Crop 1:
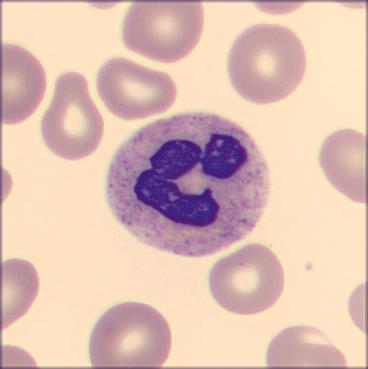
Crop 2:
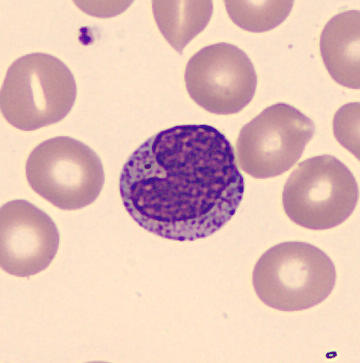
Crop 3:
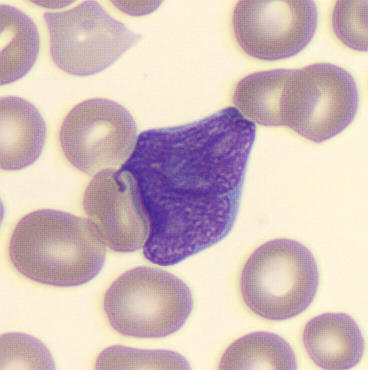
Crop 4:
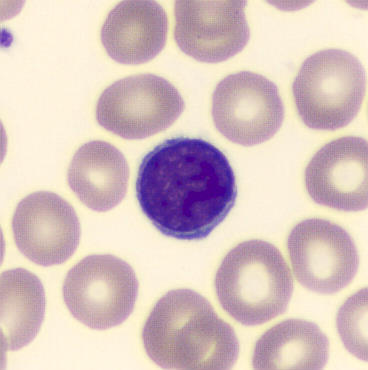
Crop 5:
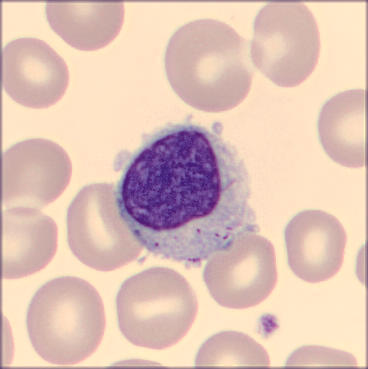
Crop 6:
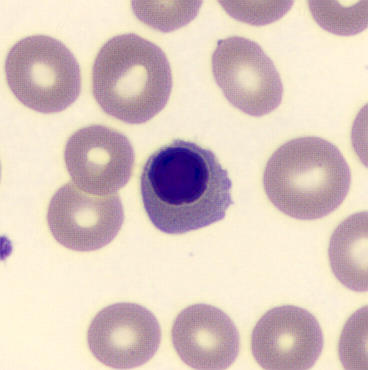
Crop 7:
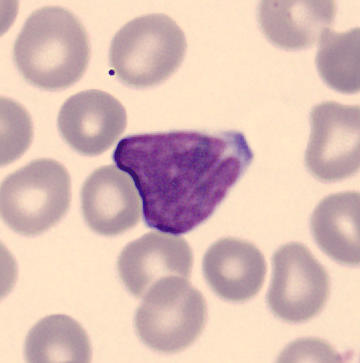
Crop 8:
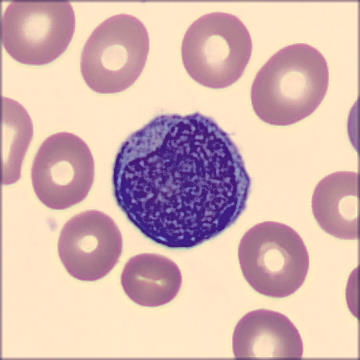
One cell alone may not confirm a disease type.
Stained blood films; one typed cell per picture, not always from one patient.
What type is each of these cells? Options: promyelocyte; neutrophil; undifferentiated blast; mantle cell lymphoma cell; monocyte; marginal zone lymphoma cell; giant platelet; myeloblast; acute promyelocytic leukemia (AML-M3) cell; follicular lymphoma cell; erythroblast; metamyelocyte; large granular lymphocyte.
Crop 1: neutrophil
Crop 2: metamyelocyte
Crop 3: undifferentiated blast
Crop 4: marginal zone lymphoma cell
Crop 5: large granular lymphocyte
Crop 6: erythroblast
Crop 7: follicular lymphoma cell
Crop 8: acute promyelocytic leukemia (AML-M3) cell